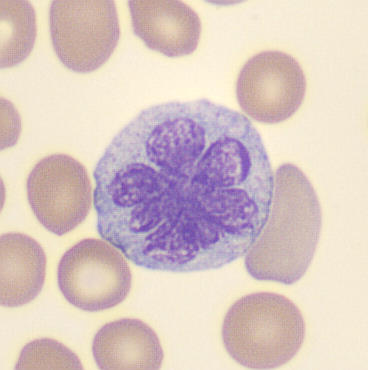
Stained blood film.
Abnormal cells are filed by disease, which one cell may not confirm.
Classified as a monocyte.